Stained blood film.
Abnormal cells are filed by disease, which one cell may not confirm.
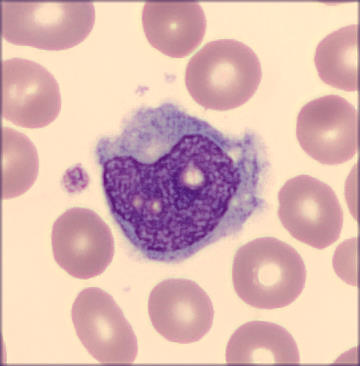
Classified as a monocyte.